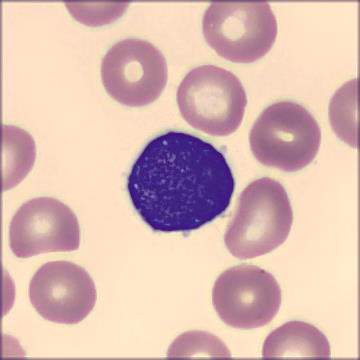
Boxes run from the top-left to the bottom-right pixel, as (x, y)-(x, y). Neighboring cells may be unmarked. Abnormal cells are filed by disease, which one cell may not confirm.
Blood smear, cell morphology.
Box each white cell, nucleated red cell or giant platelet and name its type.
Undifferentiated blast: (125, 129)-(236, 234)